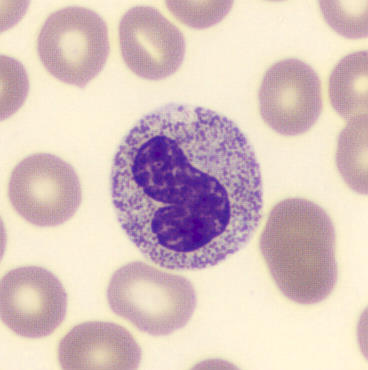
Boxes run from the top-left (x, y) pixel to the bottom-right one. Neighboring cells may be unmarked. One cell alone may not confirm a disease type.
Peripheral blood smear.
Neutrophil: (106, 100) to (267, 273)